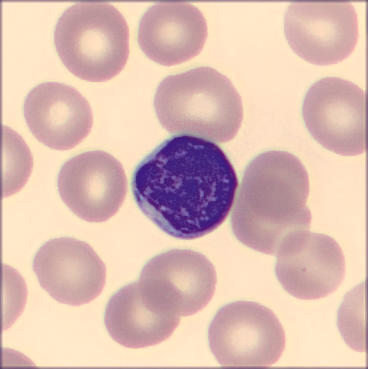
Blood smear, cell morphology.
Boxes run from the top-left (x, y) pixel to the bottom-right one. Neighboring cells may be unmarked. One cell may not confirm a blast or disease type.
Chronic lymphocytic leukemia cell: (129, 133) to (238, 240)